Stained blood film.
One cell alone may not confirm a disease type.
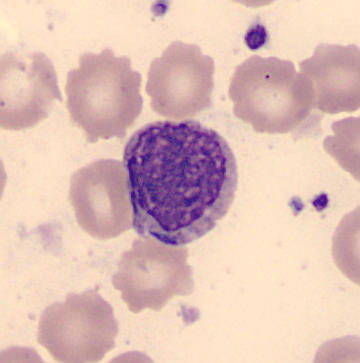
The cell is a myelocyte.